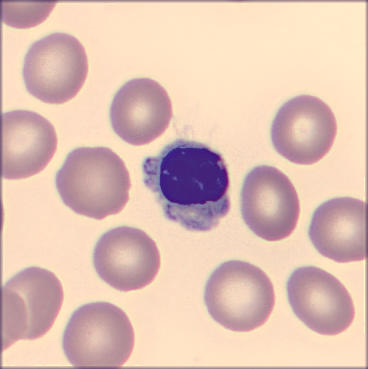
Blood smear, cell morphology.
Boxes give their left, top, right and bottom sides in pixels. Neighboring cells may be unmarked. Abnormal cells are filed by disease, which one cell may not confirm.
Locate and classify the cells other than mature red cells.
Erythroblast: left=142, top=135, right=231, bottom=231